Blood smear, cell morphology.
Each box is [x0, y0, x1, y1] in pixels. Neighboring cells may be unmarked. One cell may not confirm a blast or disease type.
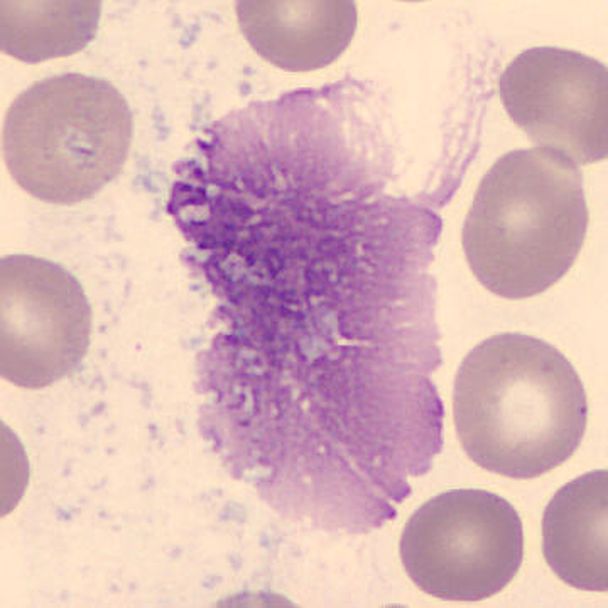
Lysed cell: [174, 100, 442, 540]